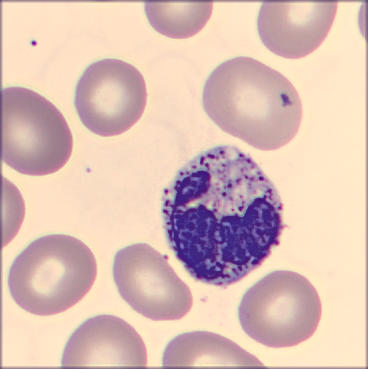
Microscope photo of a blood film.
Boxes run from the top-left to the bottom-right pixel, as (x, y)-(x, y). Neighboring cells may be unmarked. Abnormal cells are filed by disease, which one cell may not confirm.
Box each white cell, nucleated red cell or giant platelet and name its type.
Basophil: (159, 141)-(285, 287)